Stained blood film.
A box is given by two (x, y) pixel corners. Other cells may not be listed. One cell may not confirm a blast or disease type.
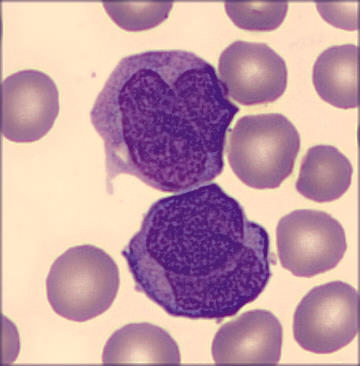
Acute promyelocytic leukemia (AML-M3) cell: (90, 47)-(237, 194)
Acute promyelocytic leukemia (AML-M3) cell: (121, 179)-(271, 321)